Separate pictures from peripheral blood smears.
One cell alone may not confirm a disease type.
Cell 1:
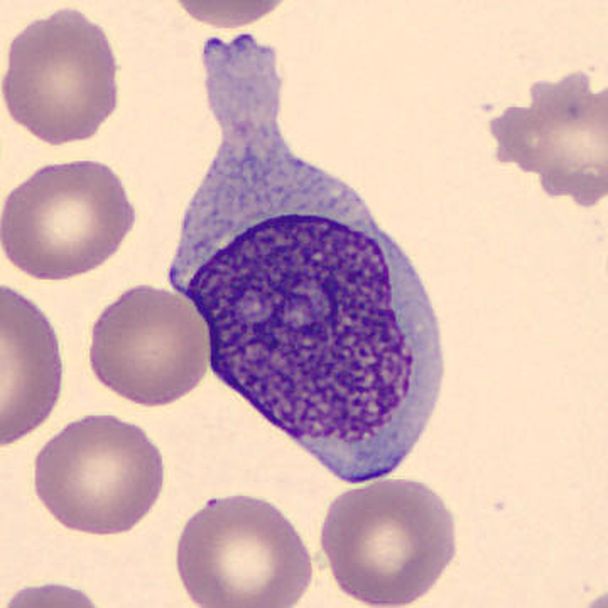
Myeloblast.
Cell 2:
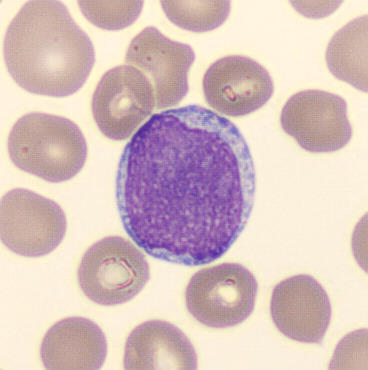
Monoblast.
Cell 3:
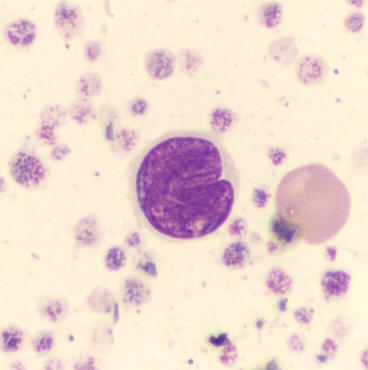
Sézary cell.
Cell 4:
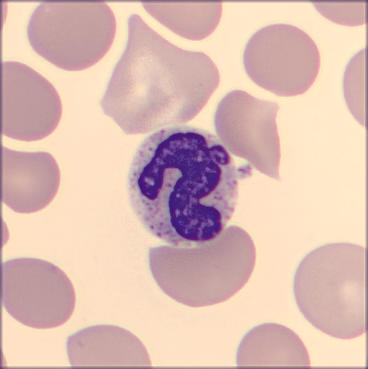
Neutrophil.
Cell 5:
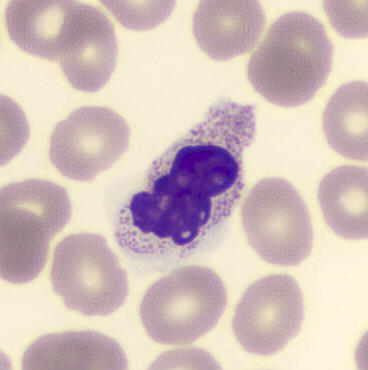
Neutrophil.
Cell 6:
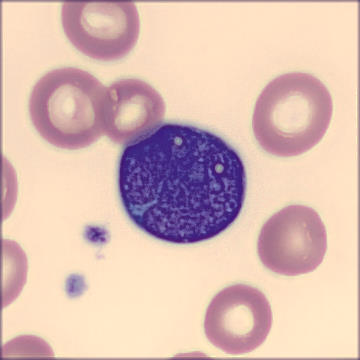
Undifferentiated blast.